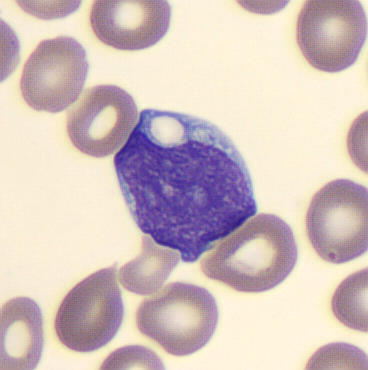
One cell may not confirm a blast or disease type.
Blood smear, cell morphology.
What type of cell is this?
This is a myeloblast.